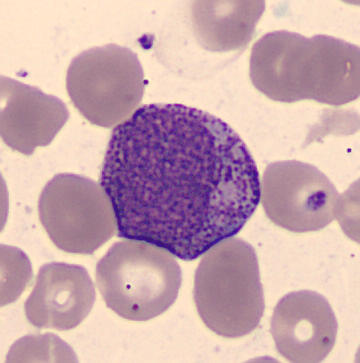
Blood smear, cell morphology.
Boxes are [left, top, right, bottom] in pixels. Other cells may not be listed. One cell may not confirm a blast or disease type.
Promyelocyte: [97, 98, 259, 262]